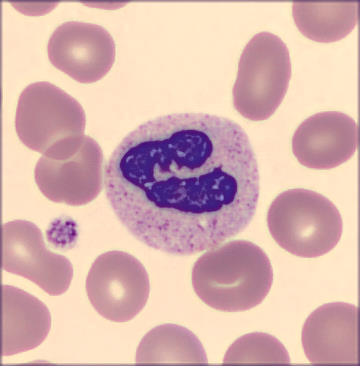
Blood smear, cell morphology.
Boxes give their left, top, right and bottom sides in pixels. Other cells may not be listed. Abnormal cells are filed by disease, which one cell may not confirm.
left=104, top=108, right=261, bottom=256: neutrophil